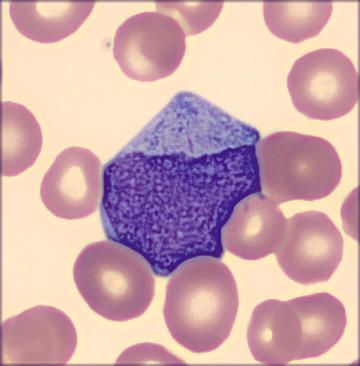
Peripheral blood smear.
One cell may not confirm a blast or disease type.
Classified as a myeloblast.